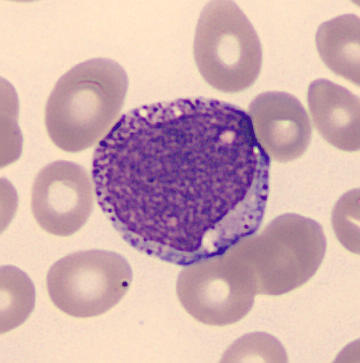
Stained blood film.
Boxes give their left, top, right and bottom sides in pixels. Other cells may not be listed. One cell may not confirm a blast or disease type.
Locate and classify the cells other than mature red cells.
Promyelocyte: left=89, top=94, right=266, bottom=266